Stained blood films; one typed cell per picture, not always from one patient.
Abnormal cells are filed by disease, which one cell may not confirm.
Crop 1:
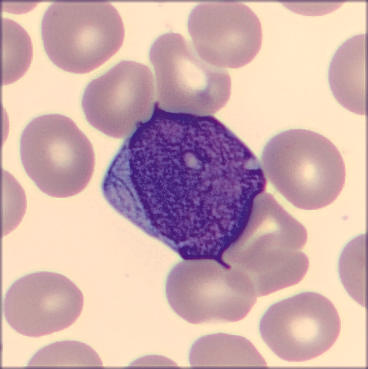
Myeloblast.
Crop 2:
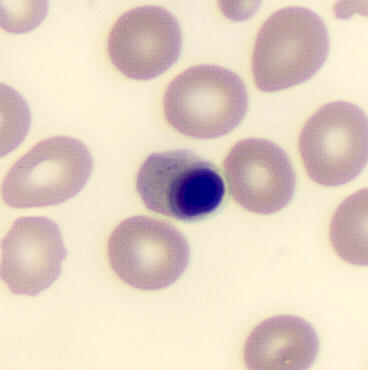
Erythroblast.
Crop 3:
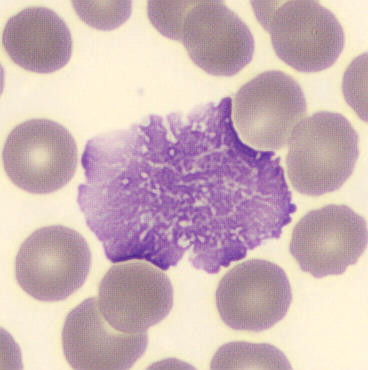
Lysed cell.